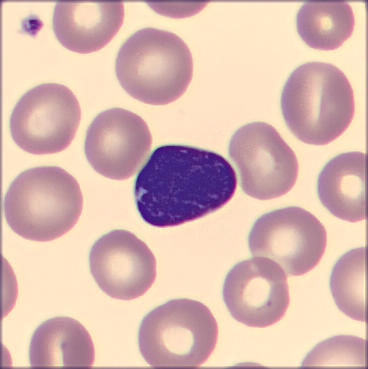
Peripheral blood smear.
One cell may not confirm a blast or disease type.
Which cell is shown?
Follicular lymphoma cell.